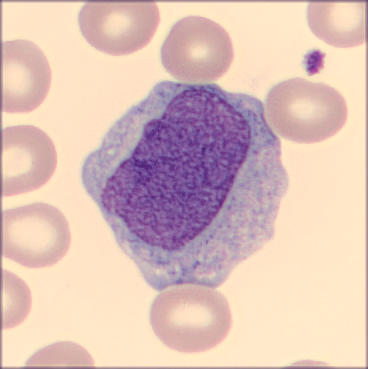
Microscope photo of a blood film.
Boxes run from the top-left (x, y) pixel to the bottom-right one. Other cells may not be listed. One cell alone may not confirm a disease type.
(81, 73) to (288, 289): monoblast